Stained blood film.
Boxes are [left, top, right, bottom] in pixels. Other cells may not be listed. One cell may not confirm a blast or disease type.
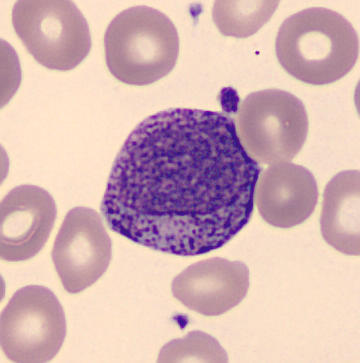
Promyelocyte: [100, 103, 259, 256]